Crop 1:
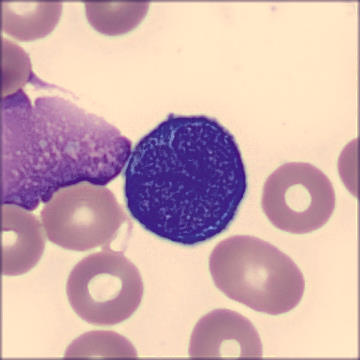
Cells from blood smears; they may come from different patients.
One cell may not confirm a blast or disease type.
Acute promyelocytic leukemia (AML-M3) cell.
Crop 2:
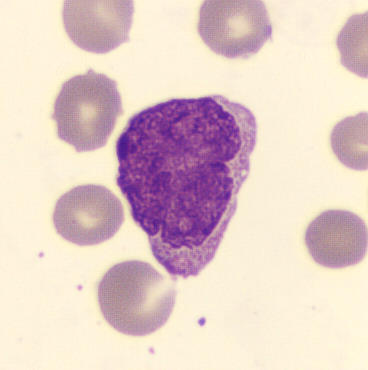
Acute promyelocytic leukemia (AML-M3) cell.
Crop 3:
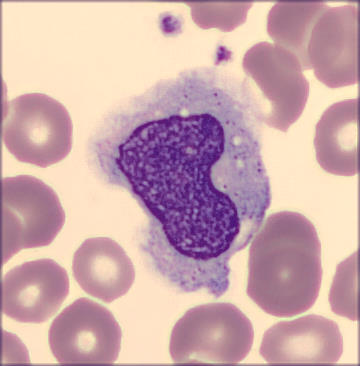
Monocyte.
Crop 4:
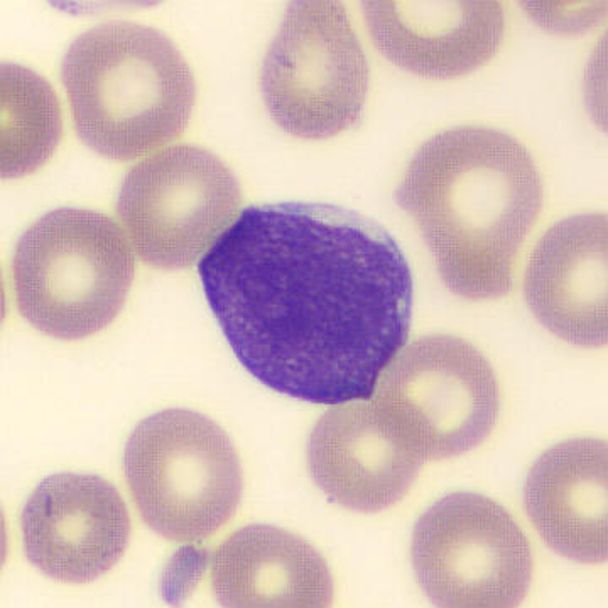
Myeloblast.
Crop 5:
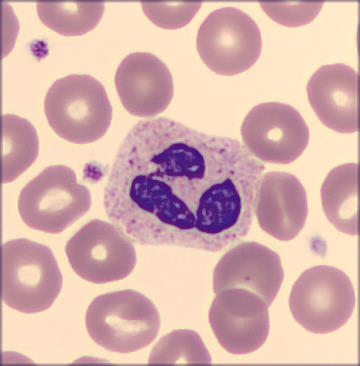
Neutrophil.
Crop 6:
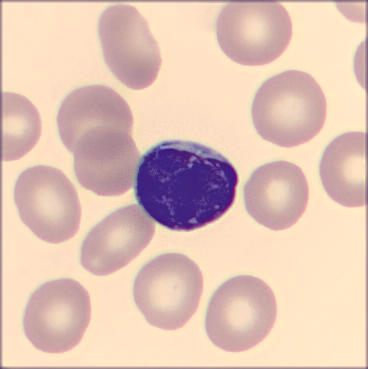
Chronic lymphocytic leukemia cell.